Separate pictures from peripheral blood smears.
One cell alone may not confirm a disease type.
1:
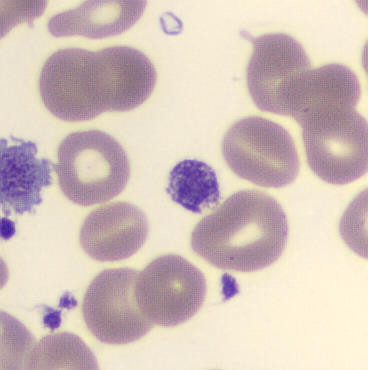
Giant platelet.
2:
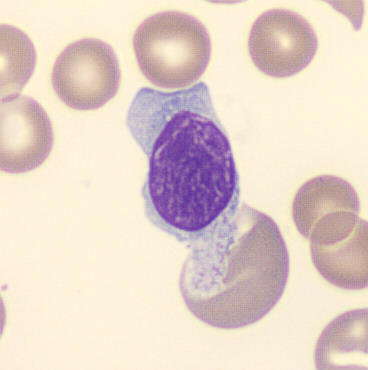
Hyperbasophilic/activated lymphocyte.
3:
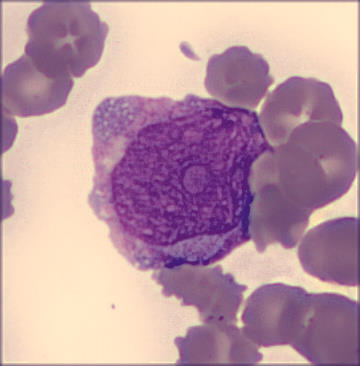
Acute promyelocytic leukemia (AML-M3) cell.
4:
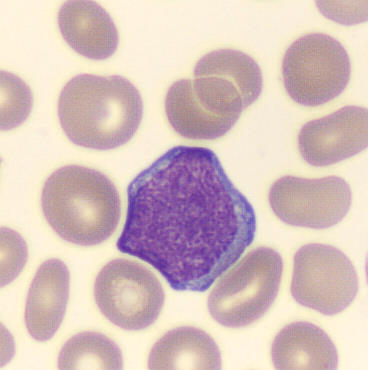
Undifferentiated blast.